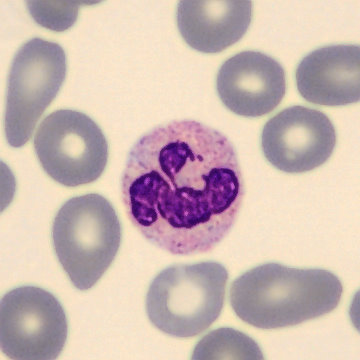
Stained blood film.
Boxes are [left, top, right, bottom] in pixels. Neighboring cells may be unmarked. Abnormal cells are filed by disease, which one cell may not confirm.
Neutrophil: [120, 116, 246, 257]